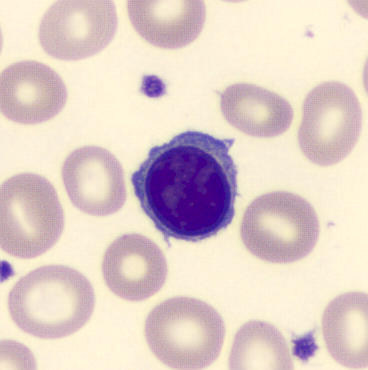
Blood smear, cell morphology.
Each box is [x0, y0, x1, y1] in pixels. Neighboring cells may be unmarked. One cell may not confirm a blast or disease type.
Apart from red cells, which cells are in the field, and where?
Lymphocyte: [131, 126, 241, 242]